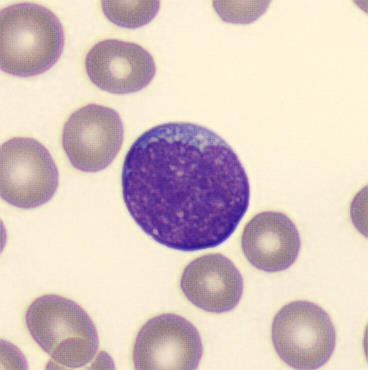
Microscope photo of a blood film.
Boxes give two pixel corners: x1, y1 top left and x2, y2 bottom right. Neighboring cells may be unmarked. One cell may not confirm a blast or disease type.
Lymphoblast: x1=118 y1=118 x2=254 y2=255